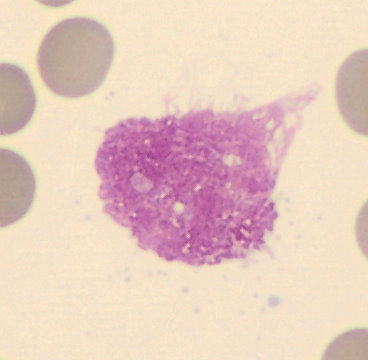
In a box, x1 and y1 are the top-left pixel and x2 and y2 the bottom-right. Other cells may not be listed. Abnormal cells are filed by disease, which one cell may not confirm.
Microscope photo of a blood film.
x1=92 y1=99 x2=301 y2=270: lysed cell